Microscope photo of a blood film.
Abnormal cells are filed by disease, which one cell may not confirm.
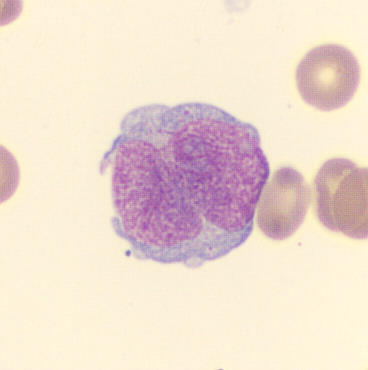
Acute promyelocytic leukemia (AML-M3) cell.